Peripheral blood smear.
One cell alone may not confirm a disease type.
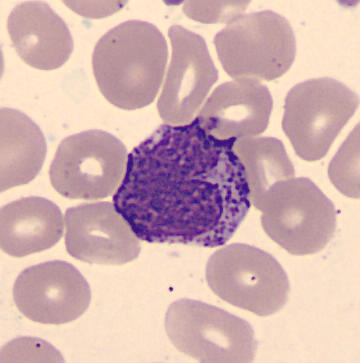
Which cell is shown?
Metamyelocyte.